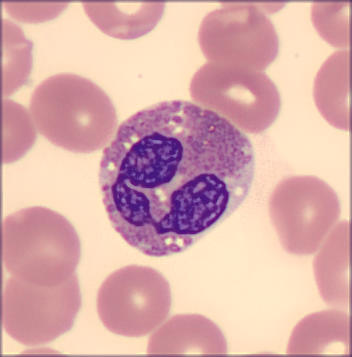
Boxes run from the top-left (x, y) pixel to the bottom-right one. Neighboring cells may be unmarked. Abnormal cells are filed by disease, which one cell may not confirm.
Peripheral blood smear.
(98, 97) to (256, 257): eosinophil